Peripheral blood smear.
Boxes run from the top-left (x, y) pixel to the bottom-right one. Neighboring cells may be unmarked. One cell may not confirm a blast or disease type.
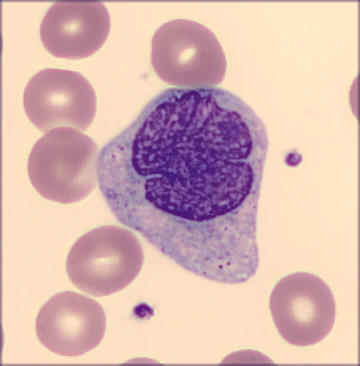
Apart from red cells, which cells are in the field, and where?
Monocyte: (96, 85) to (267, 285)